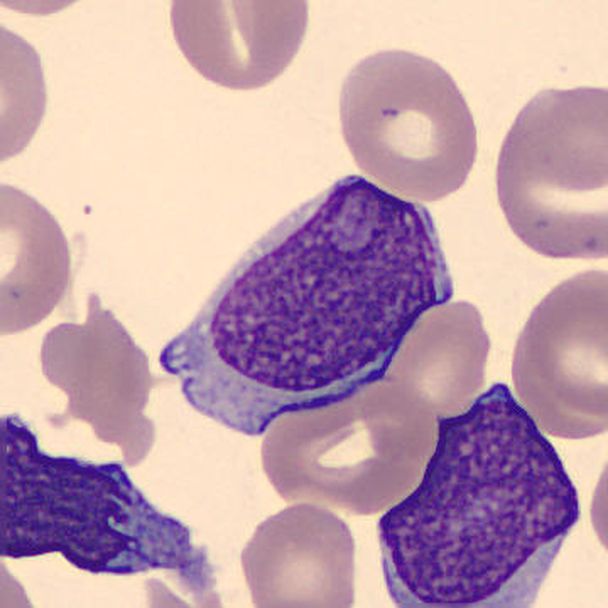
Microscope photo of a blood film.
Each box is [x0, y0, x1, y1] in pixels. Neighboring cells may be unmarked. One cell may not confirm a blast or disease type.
Myeloblast: [161, 175, 458, 439]
Myeloblast: [365, 420, 589, 608]